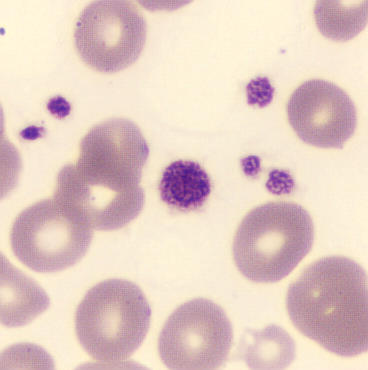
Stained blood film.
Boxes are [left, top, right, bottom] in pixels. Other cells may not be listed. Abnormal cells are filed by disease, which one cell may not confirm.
Giant platelet: [147, 147, 220, 229]